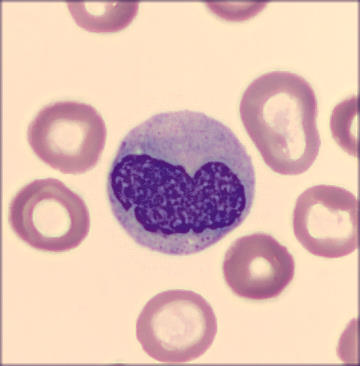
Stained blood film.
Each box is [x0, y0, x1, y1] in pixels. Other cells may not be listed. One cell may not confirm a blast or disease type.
[106, 107, 256, 256]: monocyte